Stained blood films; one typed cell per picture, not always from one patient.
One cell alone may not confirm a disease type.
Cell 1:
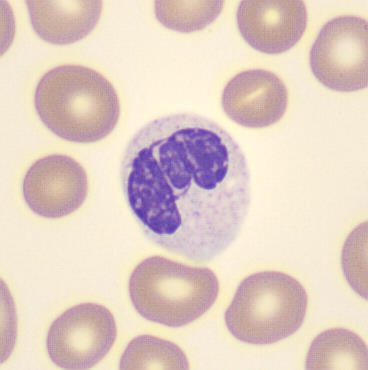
Neutrophil.
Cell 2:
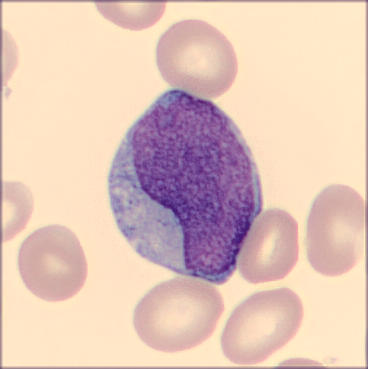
Monoblast.
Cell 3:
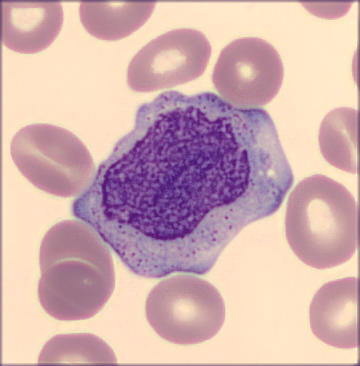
Monocyte.
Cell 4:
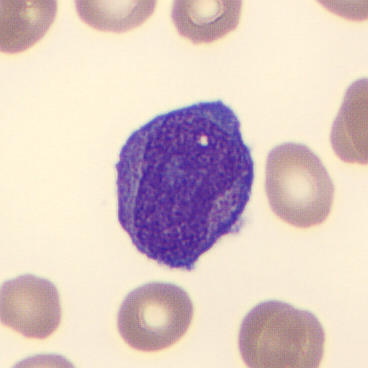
Acute promyelocytic leukemia (AML-M3) cell.